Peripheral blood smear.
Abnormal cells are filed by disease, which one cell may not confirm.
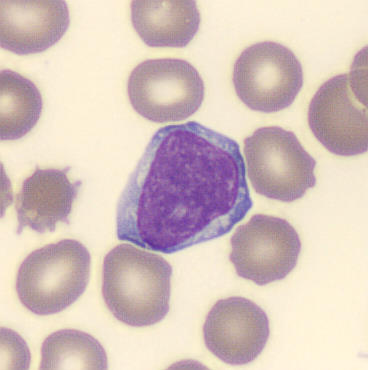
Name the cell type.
Hyperbasophilic/activated lymphocyte.